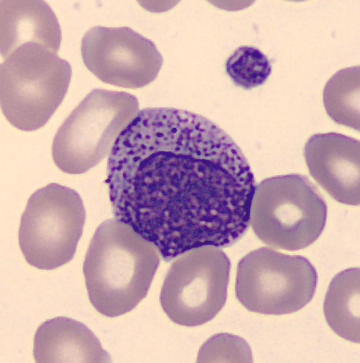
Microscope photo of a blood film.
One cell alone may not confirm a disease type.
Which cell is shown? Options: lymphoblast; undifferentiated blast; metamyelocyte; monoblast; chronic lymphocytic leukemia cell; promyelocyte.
This is a promyelocyte.